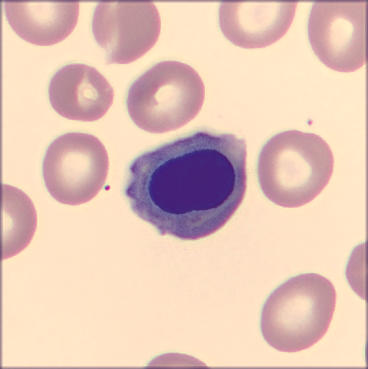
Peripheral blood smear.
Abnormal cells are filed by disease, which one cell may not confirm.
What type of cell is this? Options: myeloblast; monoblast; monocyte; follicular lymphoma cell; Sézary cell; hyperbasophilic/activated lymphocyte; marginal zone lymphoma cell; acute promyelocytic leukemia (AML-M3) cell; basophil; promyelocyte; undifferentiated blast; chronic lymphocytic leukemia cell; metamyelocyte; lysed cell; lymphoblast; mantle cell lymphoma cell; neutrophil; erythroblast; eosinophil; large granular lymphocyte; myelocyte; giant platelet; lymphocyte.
Erythroblast.